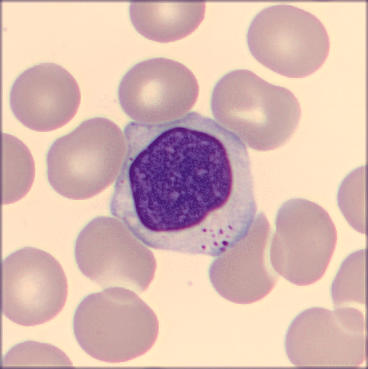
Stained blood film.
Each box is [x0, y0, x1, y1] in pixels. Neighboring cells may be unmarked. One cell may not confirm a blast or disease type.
Large granular lymphocyte: [111, 108, 256, 258]